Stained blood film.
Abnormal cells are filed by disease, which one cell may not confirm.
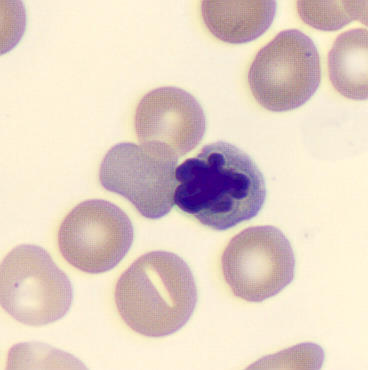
Erythroblast.